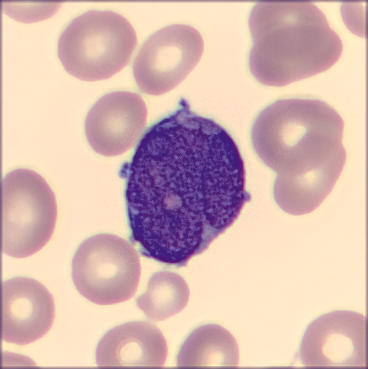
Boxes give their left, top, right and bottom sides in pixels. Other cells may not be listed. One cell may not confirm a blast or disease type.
Stained blood film.
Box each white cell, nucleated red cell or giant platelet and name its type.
Acute promyelocytic leukemia (AML-M3) cell: left=119, top=105, right=250, bottom=266